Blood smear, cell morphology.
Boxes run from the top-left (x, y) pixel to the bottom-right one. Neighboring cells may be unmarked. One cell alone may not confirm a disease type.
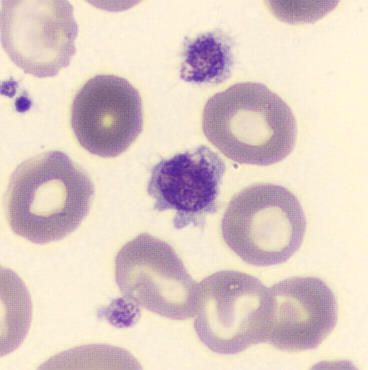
(146, 146) to (226, 224): giant platelet
(164, 19) to (225, 89): giant platelet